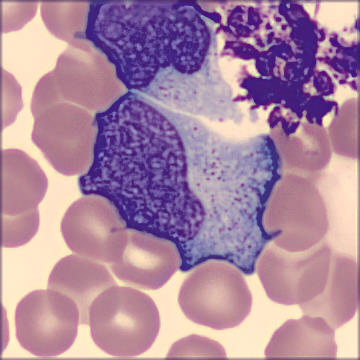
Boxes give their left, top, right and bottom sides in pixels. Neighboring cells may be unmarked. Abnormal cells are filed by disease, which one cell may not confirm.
Microscope photo of a blood film.
Lymphocyte: left=75, top=76, right=351, bottom=351